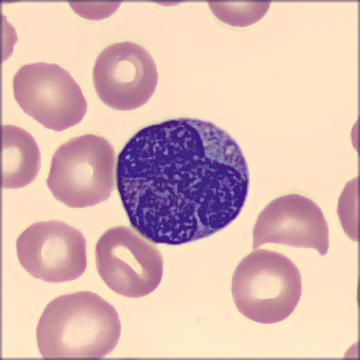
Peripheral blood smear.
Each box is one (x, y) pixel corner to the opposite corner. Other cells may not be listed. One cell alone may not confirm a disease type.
(113, 114) to (252, 247): acute promyelocytic leukemia (AML-M3) cell